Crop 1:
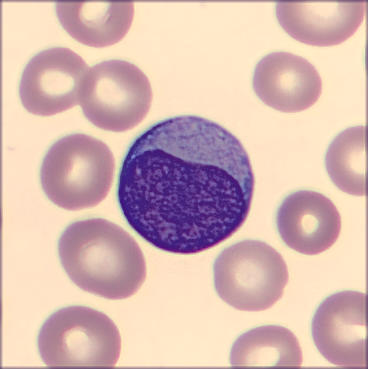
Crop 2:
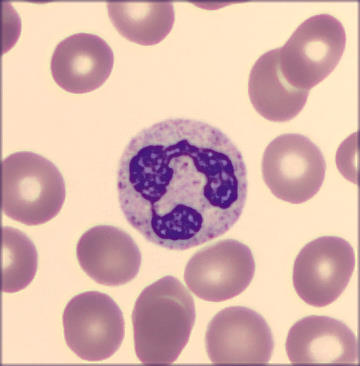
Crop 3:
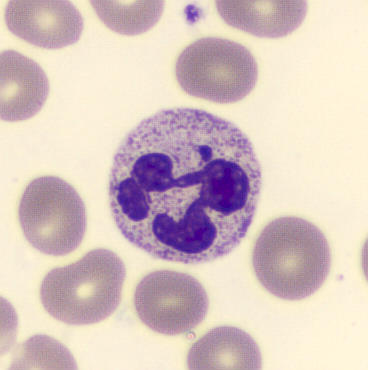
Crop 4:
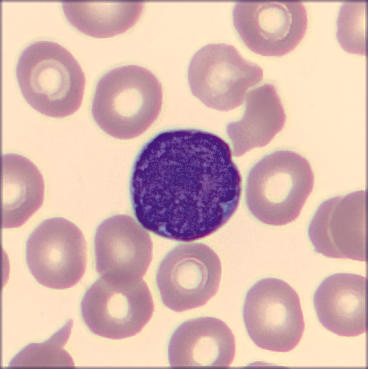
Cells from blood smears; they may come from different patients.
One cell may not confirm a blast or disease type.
Crop 1: lymphocyte
Crop 2: neutrophil
Crop 3: neutrophil
Crop 4: lymphoblast